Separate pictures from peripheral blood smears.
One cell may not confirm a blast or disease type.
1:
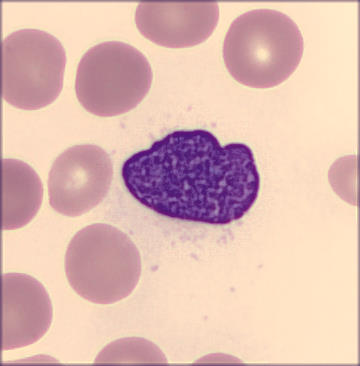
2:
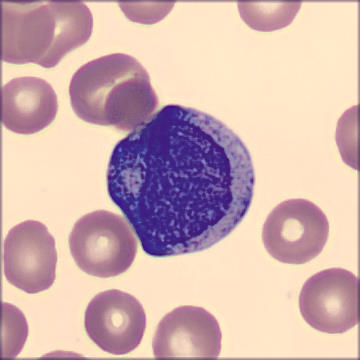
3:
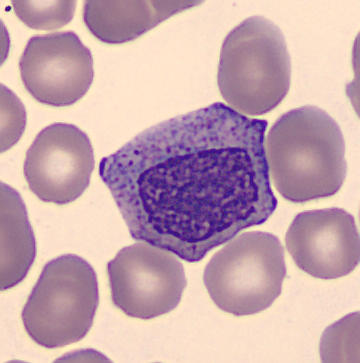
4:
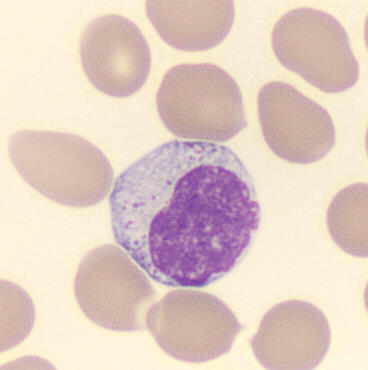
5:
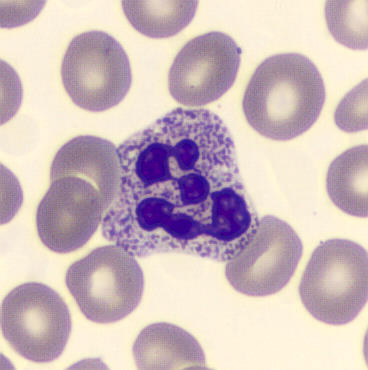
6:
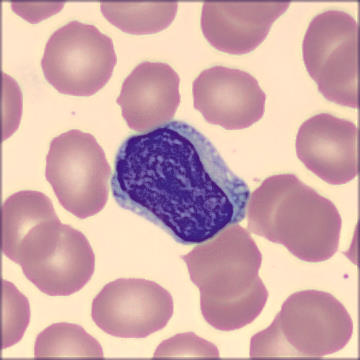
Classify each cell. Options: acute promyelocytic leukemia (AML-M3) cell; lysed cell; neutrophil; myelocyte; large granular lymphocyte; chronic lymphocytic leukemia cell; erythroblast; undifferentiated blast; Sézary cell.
1: lysed cell
2: acute promyelocytic leukemia (AML-M3) cell
3: myelocyte
4: large granular lymphocyte
5: neutrophil
6: chronic lymphocytic leukemia cell